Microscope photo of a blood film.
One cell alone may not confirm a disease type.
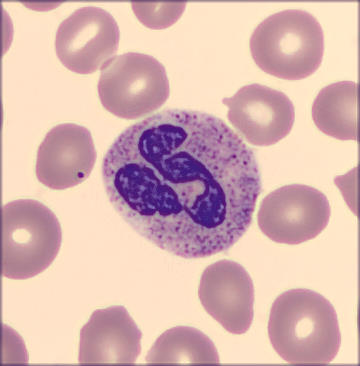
The cell is a neutrophil.